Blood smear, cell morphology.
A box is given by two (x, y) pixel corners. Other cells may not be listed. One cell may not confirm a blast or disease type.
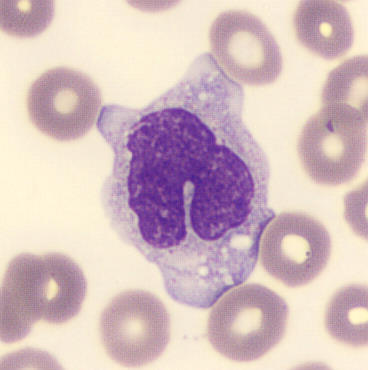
Monocyte: (101, 48)-(276, 316)